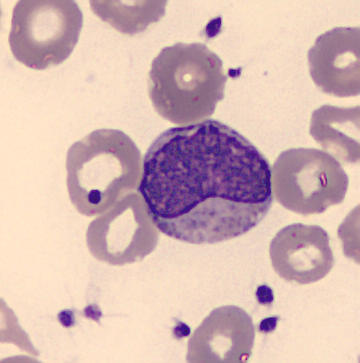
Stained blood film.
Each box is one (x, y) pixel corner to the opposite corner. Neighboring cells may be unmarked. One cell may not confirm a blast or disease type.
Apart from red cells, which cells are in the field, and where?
Metamyelocyte: (136, 116) to (274, 247)